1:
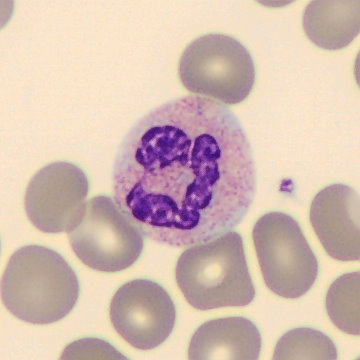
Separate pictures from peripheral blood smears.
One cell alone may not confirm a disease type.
Neutrophil.
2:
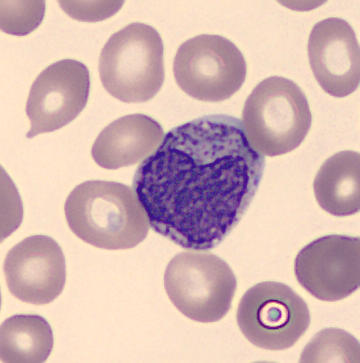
Myelocyte.
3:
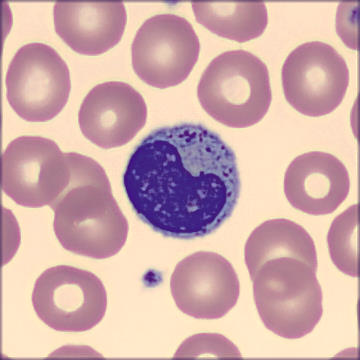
Large granular lymphocyte.